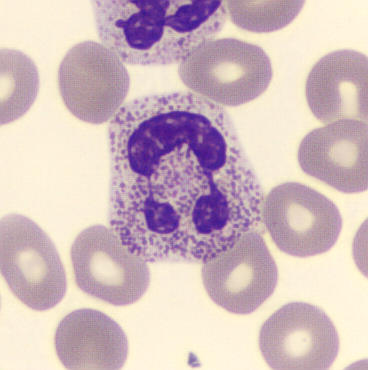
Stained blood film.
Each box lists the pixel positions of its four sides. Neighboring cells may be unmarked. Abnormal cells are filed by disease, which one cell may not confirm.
left=102, top=88, right=263, bottom=265: neutrophil